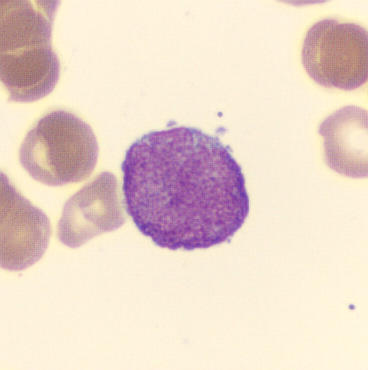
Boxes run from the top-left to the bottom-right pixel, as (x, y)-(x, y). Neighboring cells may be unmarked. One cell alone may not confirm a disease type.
Stained blood film.
(119, 121)-(253, 255): acute promyelocytic leukemia (AML-M3) cell